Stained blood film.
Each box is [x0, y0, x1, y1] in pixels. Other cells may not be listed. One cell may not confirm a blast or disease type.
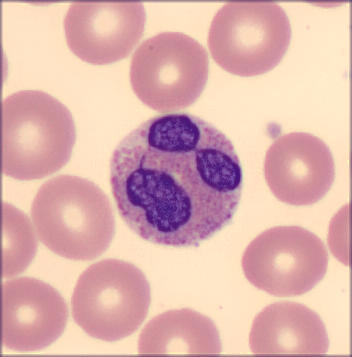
Eosinophil: [107, 112, 244, 251]